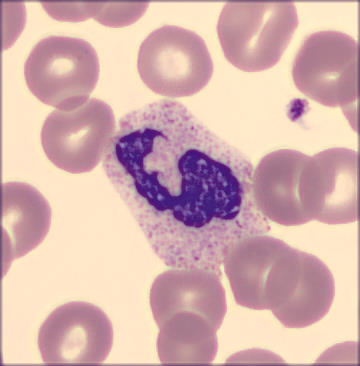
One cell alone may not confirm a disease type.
Stained blood film.
Neutrophil.